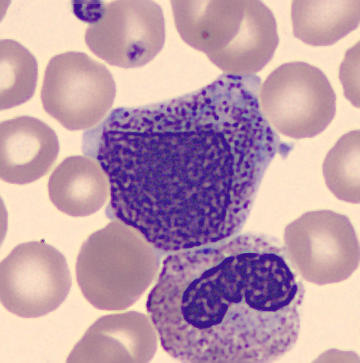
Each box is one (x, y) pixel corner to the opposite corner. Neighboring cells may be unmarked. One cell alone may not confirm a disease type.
Microscope photo of a blood film.
Promyelocyte: (85, 74) to (274, 255)